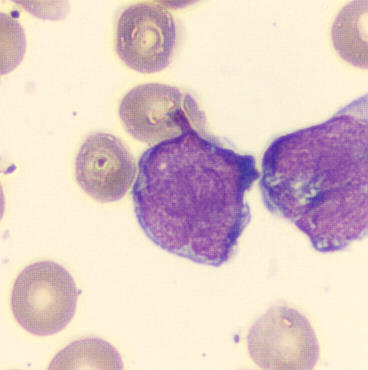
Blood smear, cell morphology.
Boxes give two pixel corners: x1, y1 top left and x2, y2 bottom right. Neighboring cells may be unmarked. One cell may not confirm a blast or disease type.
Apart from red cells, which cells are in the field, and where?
Acute promyelocytic leukemia (AML-M3) cell: x1=129 y1=118 x2=256 y2=270
Acute promyelocytic leukemia (AML-M3) cell: x1=255 y1=92 x2=368 y2=246